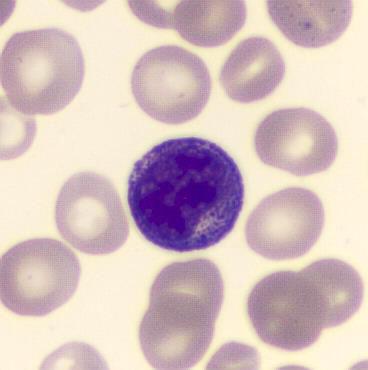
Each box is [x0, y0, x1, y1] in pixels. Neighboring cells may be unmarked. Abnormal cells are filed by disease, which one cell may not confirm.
Microscope photo of a blood film.
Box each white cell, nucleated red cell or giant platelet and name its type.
Myelocyte: [124, 133, 247, 254]